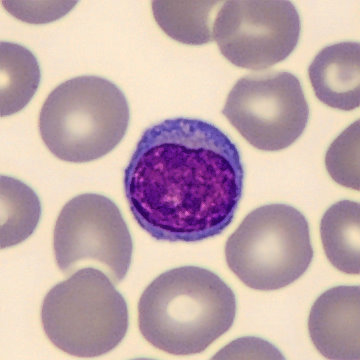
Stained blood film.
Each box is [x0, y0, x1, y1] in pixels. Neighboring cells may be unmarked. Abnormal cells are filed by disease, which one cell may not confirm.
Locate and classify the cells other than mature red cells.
Lymphocyte: [122, 113, 248, 246]